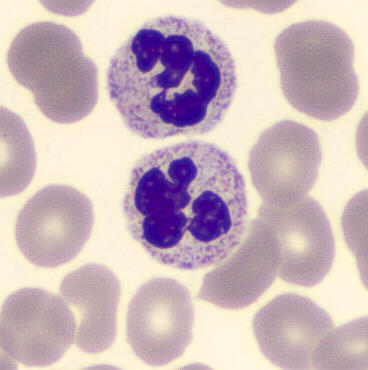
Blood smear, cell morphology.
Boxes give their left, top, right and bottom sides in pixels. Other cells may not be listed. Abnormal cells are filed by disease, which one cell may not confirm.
left=105, top=11, right=240, bottom=144: neutrophil
left=122, top=138, right=249, bottom=271: neutrophil